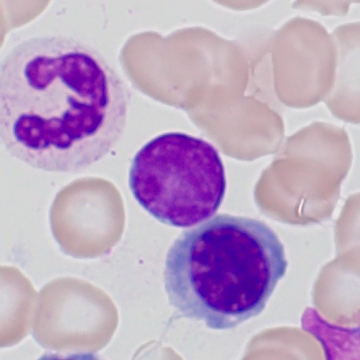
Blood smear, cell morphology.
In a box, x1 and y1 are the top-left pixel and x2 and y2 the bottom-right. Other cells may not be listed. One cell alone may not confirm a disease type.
3 cells are marked: neutrophil (1), follicular lymphoma cell (1) and erythroblast (1).
Neutrophil: x1=1 y1=31 x2=124 y2=166
Follicular lymphoma cell: x1=126 y1=129 x2=227 y2=228
Erythroblast: x1=162 y1=213 x2=254 y2=315